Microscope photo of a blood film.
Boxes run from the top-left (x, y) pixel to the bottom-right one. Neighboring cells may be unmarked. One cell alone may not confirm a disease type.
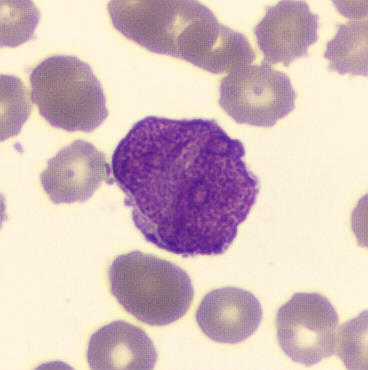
Acute promyelocytic leukemia (AML-M3) cell: (109, 113) to (260, 260)